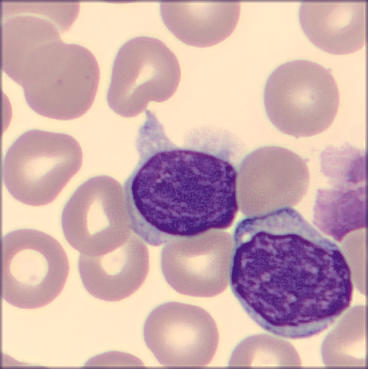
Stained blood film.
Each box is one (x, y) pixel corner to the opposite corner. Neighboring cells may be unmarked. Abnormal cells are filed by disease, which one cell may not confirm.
(124, 120) to (239, 246): chronic lymphocytic leukemia cell
(230, 206) to (352, 339): chronic lymphocytic leukemia cell